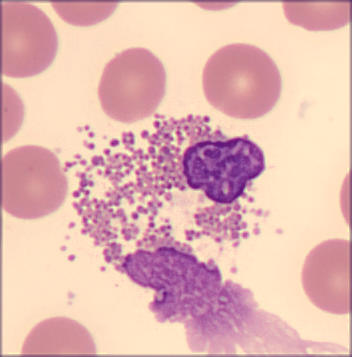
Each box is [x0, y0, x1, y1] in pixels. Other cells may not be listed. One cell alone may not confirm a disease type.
Peripheral blood smear.
Eosinophil: [78, 110, 265, 342]